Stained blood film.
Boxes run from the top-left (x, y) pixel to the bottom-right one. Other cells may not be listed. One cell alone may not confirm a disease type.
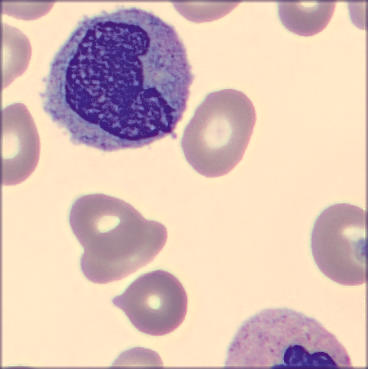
Monocyte: (42, 4) to (193, 154)
Neutrophil: (216, 268) to (335, 369)